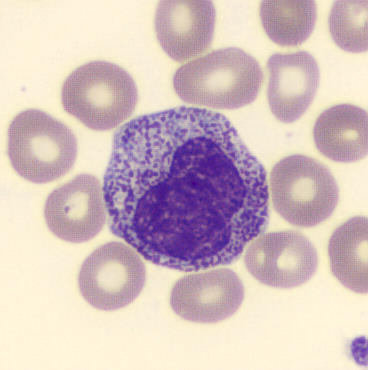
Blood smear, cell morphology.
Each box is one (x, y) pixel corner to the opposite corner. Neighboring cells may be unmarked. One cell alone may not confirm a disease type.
(98, 102) to (272, 274): myelocyte